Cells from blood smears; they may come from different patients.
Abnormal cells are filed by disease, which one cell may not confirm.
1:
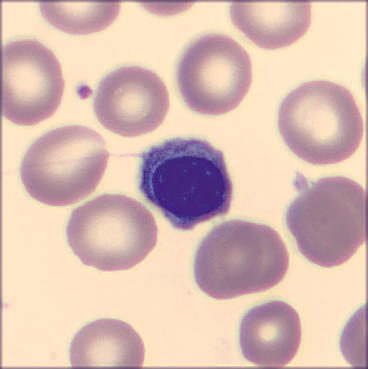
Erythroblast.
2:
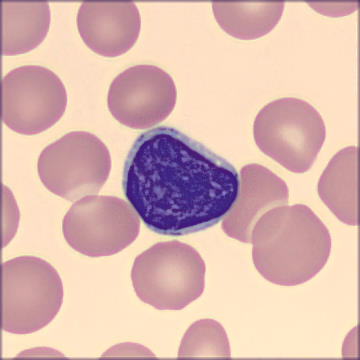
Chronic lymphocytic leukemia cell.
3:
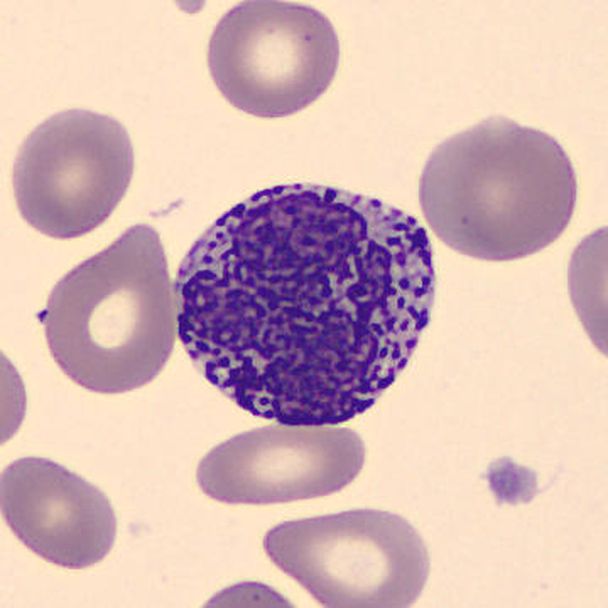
Basophil.
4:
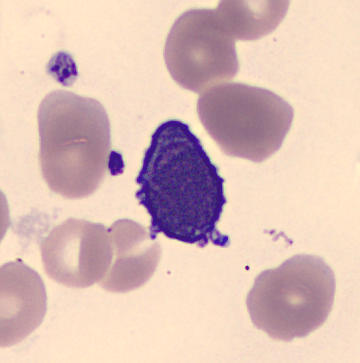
Acute promyelocytic leukemia (AML-M3) cell.